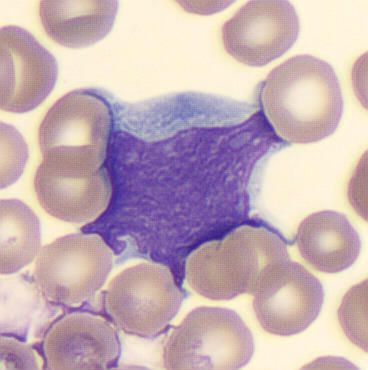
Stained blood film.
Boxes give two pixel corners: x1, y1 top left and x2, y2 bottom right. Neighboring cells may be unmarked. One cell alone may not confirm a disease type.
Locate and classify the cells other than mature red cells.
Mantle cell lymphoma cell: x1=83 y1=88 x2=278 y2=270